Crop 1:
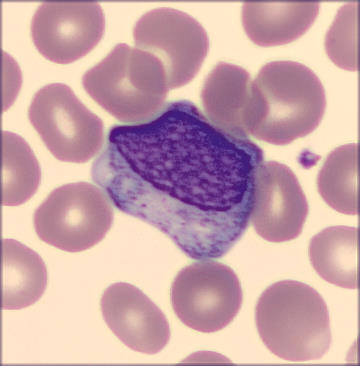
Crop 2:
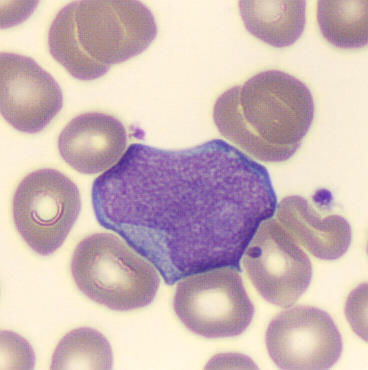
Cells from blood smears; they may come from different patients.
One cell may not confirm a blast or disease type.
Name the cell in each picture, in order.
Crop 1: myelocyte
Crop 2: undifferentiated blast